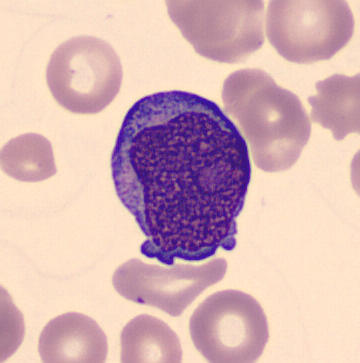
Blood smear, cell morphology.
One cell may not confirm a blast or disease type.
This is a myeloblast.